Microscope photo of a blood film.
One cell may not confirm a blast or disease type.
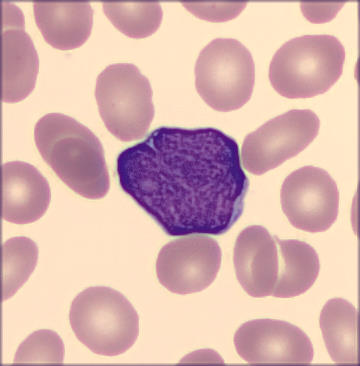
Lymphoblast.